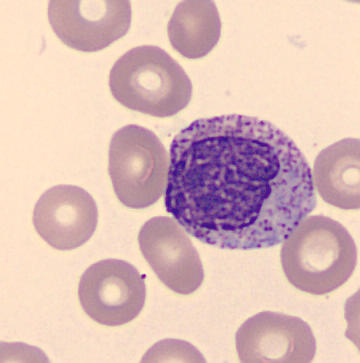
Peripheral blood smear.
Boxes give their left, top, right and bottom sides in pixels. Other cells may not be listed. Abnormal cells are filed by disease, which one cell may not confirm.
Myelocyte: left=161, top=110, right=315, bottom=251